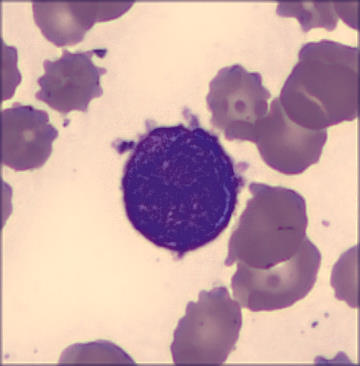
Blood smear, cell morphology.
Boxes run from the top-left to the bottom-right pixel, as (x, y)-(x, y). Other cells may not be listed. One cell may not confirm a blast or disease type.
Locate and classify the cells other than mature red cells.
Acute promyelocytic leukemia (AML-M3) cell: (119, 120)-(241, 256)